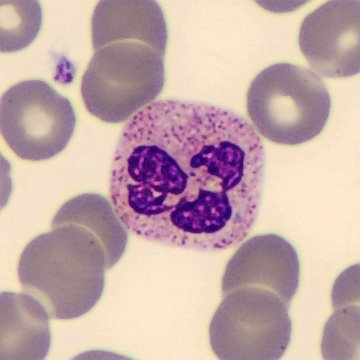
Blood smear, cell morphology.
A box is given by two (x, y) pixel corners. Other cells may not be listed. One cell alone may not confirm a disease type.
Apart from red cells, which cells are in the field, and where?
Neutrophil: (107, 95)-(268, 254)